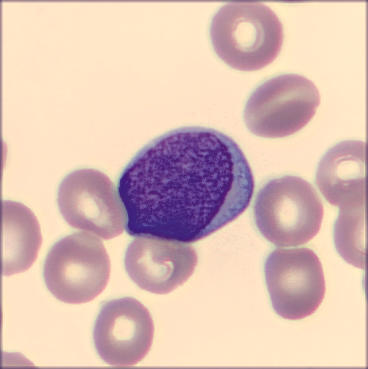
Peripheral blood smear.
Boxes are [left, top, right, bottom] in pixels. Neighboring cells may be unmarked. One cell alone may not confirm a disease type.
[116, 123, 256, 243]: myeloblast